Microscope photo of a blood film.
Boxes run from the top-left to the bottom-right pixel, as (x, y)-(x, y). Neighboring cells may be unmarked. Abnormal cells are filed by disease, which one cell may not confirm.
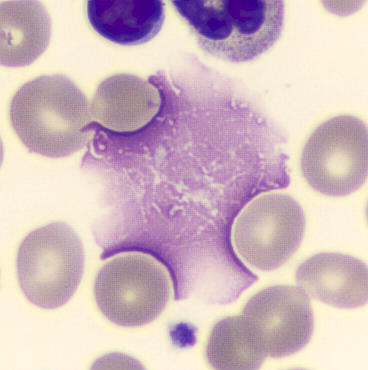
(84, 60)-(288, 305): lysed cell